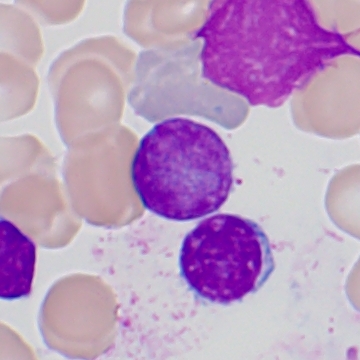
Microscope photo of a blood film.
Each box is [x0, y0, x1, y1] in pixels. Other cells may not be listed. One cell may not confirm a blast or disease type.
3 cells are marked: follicular lymphoma cell (1), lymphocyte (1) and lysed cell (1).
Follicular lymphoma cell: [127, 115, 236, 222]
Lymphocyte: [165, 220, 257, 298]
Lysed cell: [179, 3, 354, 105]